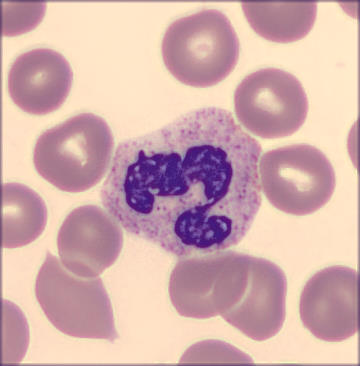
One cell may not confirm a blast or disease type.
Blood smear, cell morphology.
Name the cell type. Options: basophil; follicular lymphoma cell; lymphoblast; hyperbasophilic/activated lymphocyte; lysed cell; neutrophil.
The cell is a neutrophil.